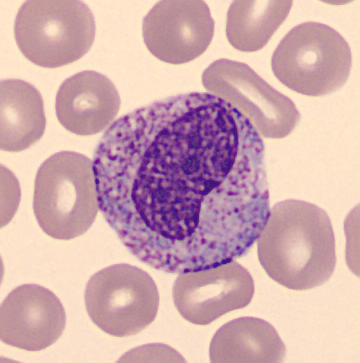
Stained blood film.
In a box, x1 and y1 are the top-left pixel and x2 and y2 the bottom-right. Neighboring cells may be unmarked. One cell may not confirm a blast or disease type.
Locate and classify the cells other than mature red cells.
Myelocyte: x1=90 y1=86 x2=271 y2=275